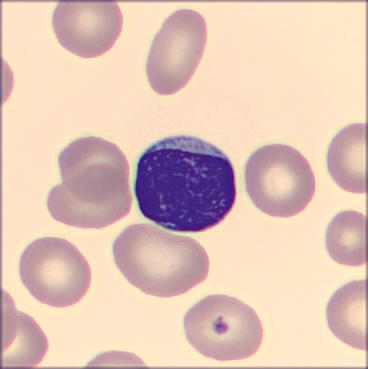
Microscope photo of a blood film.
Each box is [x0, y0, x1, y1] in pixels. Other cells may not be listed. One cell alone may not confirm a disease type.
Chronic lymphocytic leukemia cell: [132, 133, 237, 234]